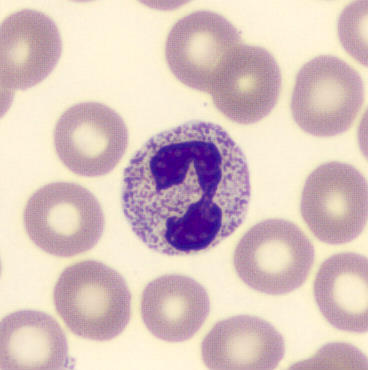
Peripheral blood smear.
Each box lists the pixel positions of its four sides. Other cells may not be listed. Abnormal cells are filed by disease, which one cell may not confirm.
Neutrophil: left=119, top=118, right=254, bottom=259